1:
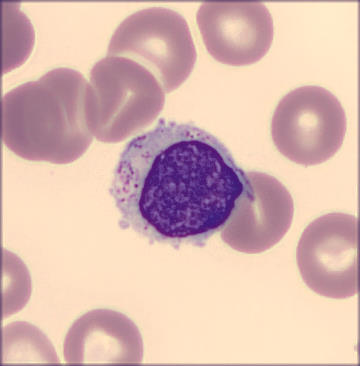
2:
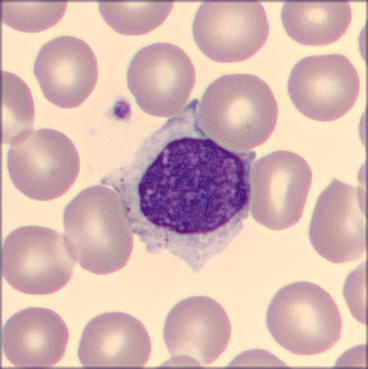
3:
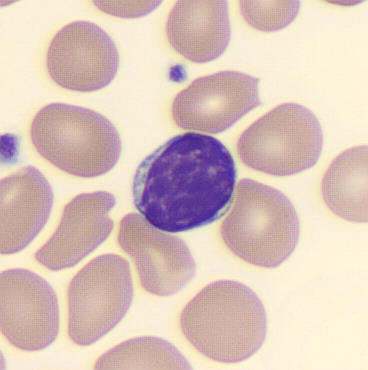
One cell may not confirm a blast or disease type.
Cells from blood smears; they may come from different patients.
1: large granular lymphocyte
2: large granular lymphocyte
3: chronic lymphocytic leukemia cell